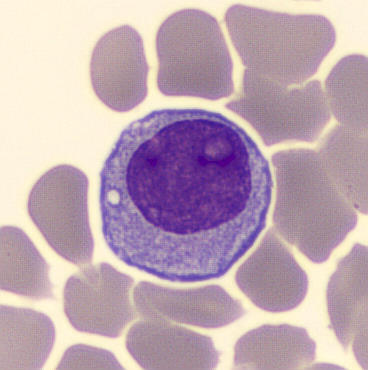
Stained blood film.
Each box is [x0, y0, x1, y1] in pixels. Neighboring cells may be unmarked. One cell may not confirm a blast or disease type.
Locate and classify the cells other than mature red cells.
Monoblast: [93, 104, 275, 287]